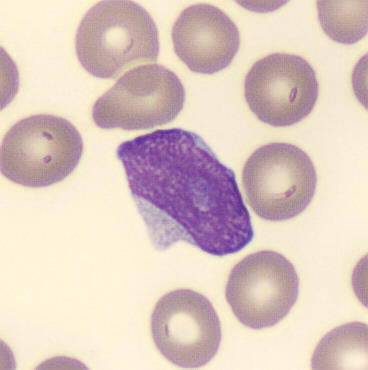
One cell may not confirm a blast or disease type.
Peripheral blood smear.
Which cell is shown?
This is an undifferentiated blast.